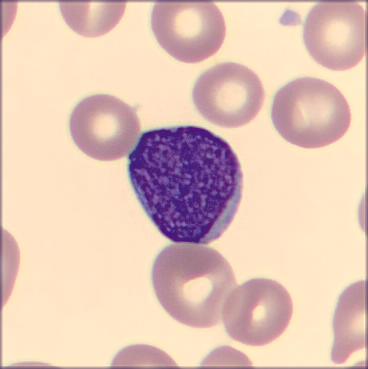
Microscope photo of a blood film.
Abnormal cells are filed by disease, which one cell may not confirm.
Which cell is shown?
This is a lymphoblast.